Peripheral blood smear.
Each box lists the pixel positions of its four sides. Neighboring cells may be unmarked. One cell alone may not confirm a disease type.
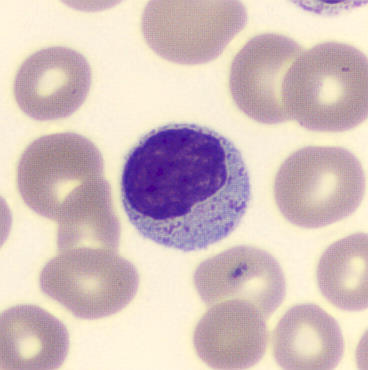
Large granular lymphocyte: left=118, top=119, right=254, bottom=254